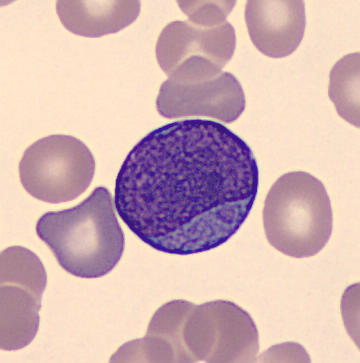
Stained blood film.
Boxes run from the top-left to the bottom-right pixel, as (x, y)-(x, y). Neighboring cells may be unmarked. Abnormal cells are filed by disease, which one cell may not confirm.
Myeloblast: (111, 117)-(261, 257)